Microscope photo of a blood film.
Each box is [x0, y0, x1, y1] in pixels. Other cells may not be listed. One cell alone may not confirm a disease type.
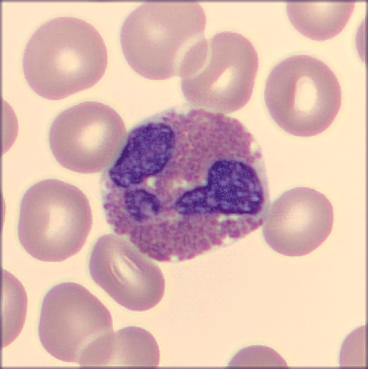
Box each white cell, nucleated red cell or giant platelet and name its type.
Eosinophil: [100, 104, 271, 262]